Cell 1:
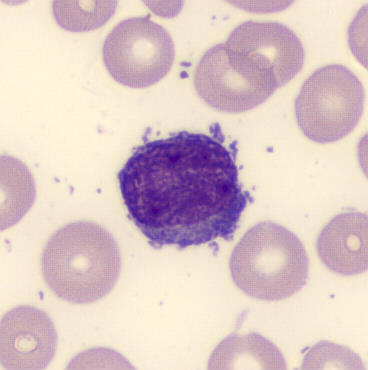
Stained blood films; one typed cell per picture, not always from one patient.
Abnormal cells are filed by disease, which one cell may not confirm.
Lymphoblast.
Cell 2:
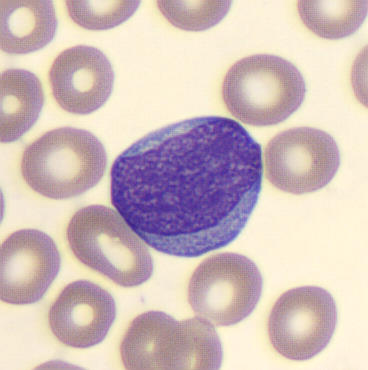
Myeloblast.